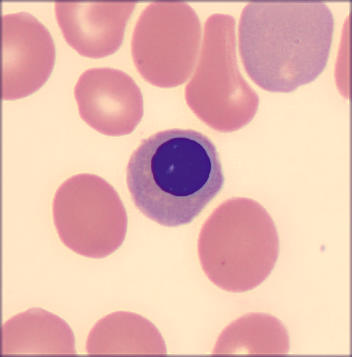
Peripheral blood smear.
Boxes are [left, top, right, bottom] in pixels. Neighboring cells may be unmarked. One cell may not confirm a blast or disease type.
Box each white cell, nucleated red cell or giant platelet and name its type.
Erythroblast: [127, 127, 224, 227]